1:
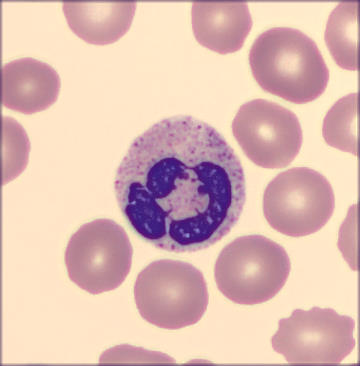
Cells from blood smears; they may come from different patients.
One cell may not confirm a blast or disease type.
Neutrophil.
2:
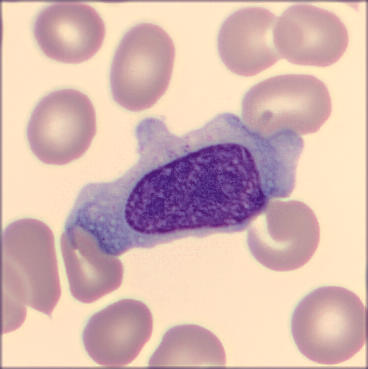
Hyperbasophilic/activated lymphocyte.
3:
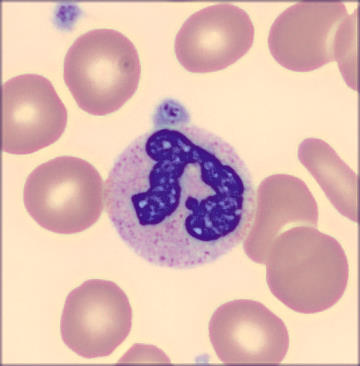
Neutrophil.